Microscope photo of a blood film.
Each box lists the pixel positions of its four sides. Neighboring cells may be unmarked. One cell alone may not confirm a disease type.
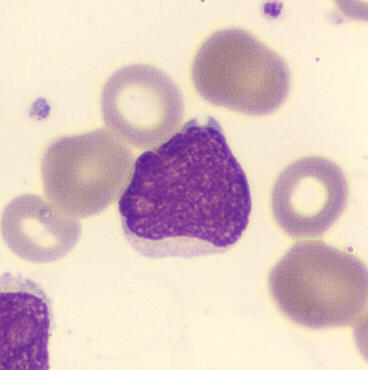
left=117, top=117, right=256, bottom=261: myeloblast